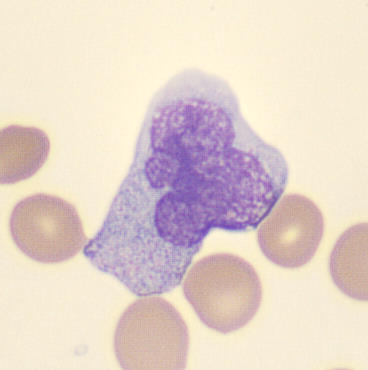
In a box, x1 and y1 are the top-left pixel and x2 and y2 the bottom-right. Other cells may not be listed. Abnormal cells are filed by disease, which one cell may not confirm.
Microscope photo of a blood film.
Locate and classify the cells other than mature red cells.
Monocyte: x1=86 y1=66 x2=286 y2=298